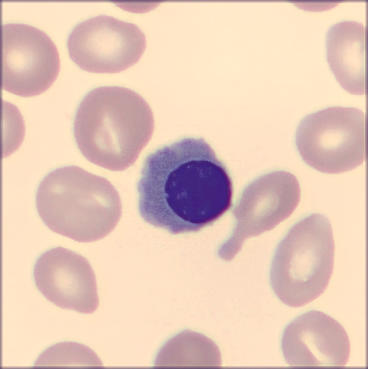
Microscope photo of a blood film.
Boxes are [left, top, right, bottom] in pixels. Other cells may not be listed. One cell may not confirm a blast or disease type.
Erythroblast: [136, 136, 232, 235]